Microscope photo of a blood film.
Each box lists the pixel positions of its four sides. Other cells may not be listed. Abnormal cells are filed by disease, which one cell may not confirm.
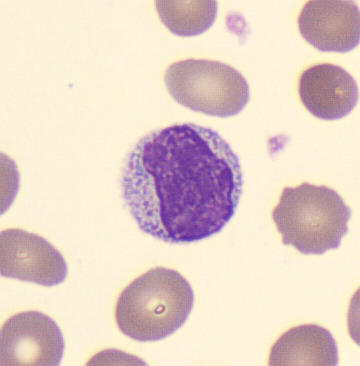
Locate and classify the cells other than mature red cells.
Lymphocyte: left=118, top=120, right=245, bottom=247